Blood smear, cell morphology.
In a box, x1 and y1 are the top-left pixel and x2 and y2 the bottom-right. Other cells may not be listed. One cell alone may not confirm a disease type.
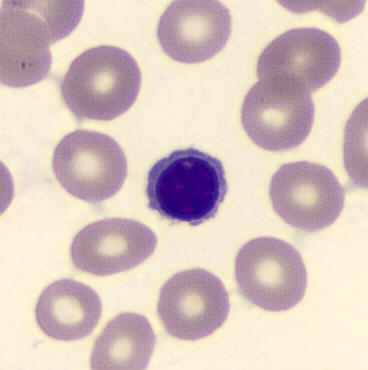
Erythroblast: x1=141 y1=145 x2=231 y2=225